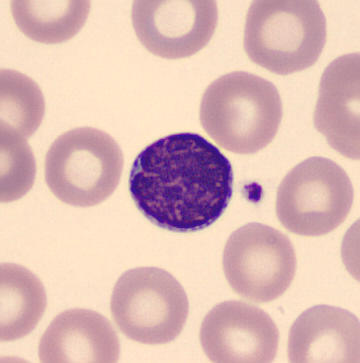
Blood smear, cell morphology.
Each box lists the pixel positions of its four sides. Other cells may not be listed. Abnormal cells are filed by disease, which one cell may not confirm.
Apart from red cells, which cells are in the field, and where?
Chronic lymphocytic leukemia cell: left=126, top=131, right=234, bottom=234